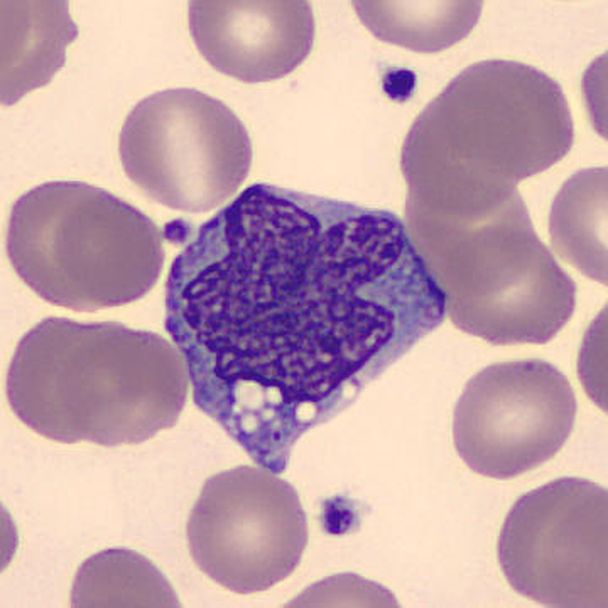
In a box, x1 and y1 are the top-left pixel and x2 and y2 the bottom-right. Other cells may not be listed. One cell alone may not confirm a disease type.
Microscope photo of a blood film.
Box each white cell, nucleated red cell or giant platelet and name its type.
Monocyte: x1=158 y1=178 x2=446 y2=474